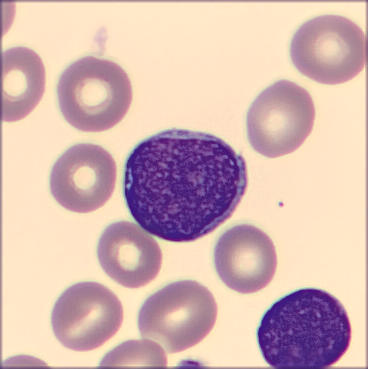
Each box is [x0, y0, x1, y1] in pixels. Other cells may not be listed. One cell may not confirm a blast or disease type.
Microscope photo of a blood film.
Lymphoblast: [121, 125, 248, 242]
Lymphoblast: [254, 284, 352, 368]